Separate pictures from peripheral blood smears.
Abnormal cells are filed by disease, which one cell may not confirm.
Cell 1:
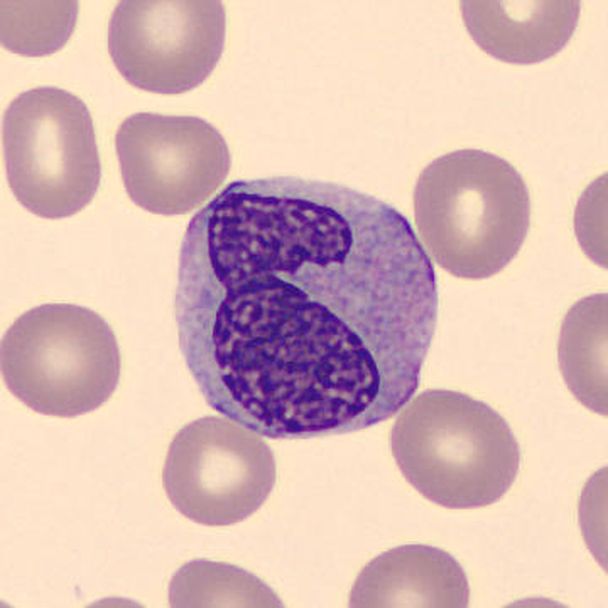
Monocyte.
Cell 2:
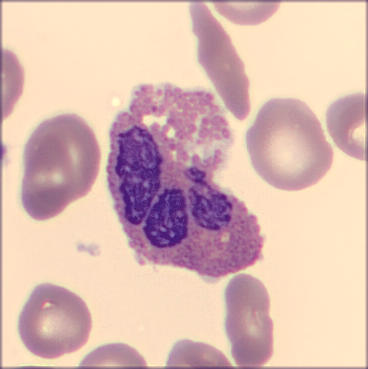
Eosinophil.